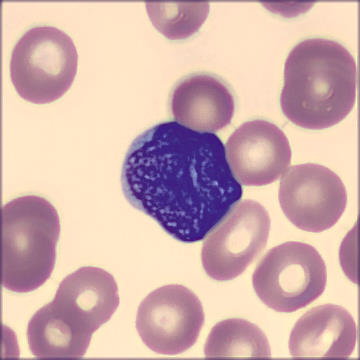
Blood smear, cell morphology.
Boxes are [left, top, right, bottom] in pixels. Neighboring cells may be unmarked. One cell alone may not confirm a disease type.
Undifferentiated blast: [119, 119, 243, 243]